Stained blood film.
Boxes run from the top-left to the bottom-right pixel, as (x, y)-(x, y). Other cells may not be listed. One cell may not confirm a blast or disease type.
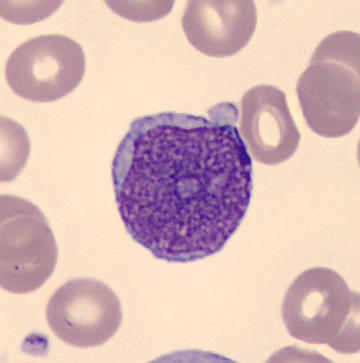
(110, 105)-(254, 264): myeloblast